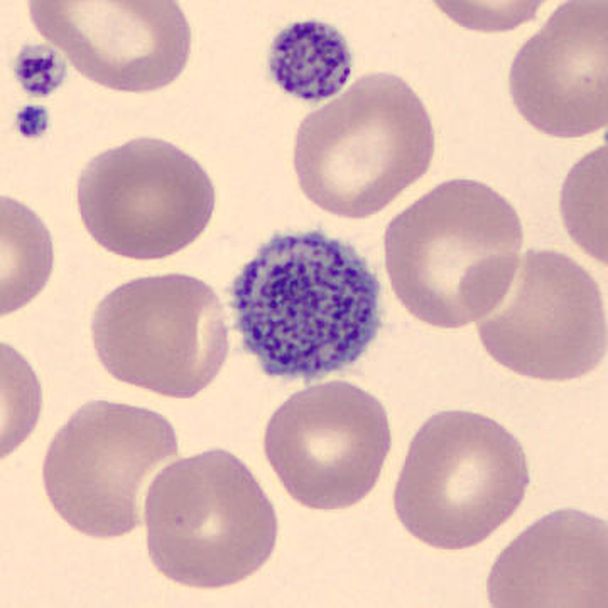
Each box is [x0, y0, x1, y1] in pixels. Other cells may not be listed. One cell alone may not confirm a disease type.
Stained blood film.
Giant platelet: [231, 227, 382, 381]